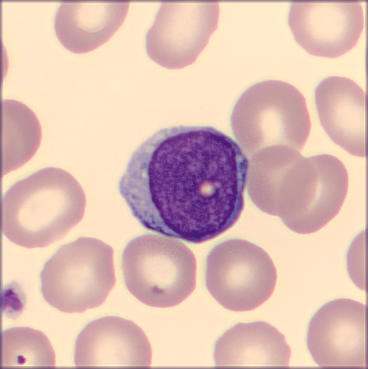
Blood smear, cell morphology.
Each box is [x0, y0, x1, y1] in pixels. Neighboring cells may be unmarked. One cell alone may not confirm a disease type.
Lymphocyte: [120, 123, 248, 245]